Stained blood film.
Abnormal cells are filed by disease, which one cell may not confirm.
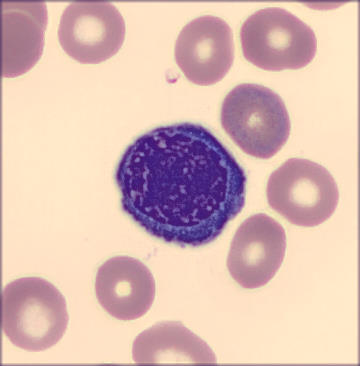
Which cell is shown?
Erythroblast.